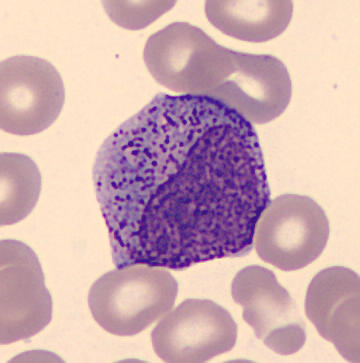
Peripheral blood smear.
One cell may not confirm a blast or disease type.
The cell is a promyelocyte.